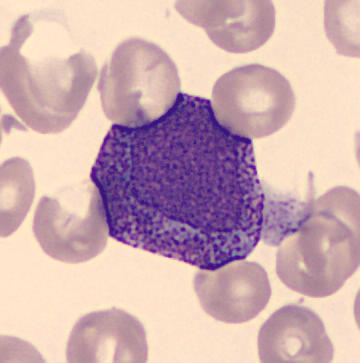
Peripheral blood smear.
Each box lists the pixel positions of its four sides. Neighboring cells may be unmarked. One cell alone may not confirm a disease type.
Promyelocyte: left=88, top=91, right=264, bottom=272